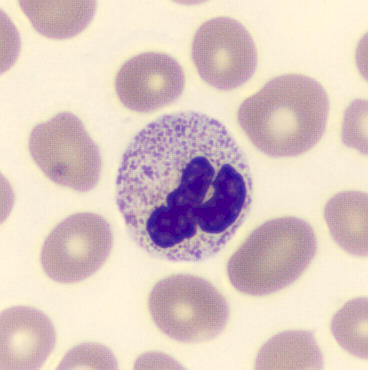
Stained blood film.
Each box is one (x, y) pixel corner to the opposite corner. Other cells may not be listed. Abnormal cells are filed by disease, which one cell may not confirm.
(112, 109) to (254, 265): neutrophil